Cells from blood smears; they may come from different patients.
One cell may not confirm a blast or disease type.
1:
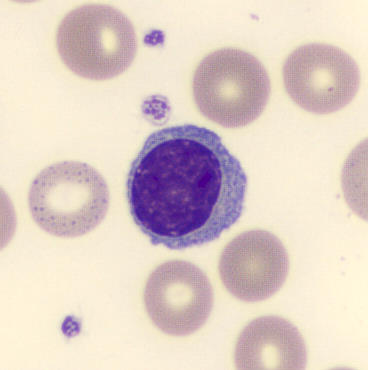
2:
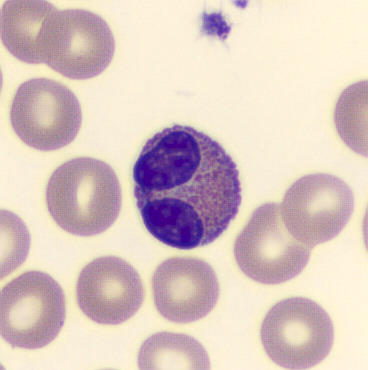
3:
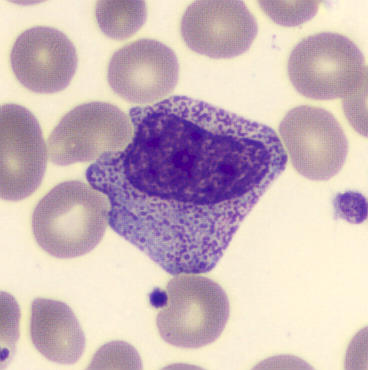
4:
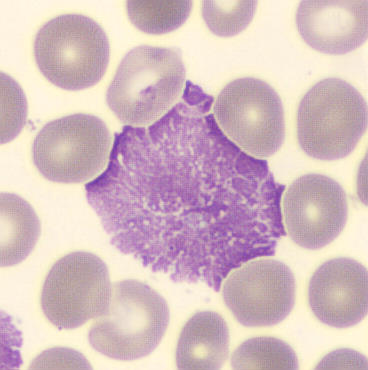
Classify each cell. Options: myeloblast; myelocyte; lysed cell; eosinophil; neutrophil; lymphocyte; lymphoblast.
1: lymphocyte
2: eosinophil
3: myelocyte
4: lysed cell